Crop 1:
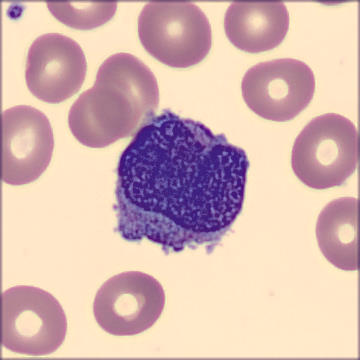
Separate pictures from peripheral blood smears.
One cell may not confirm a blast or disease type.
Acute promyelocytic leukemia (AML-M3) cell.
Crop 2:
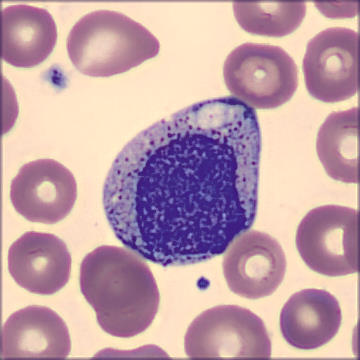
Acute promyelocytic leukemia (AML-M3) cell.
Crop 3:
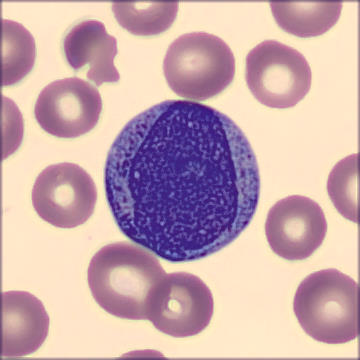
Acute promyelocytic leukemia (AML-M3) cell.